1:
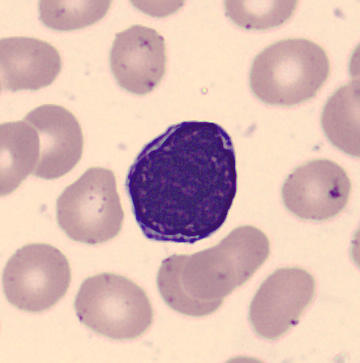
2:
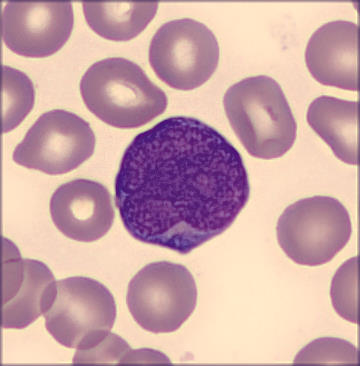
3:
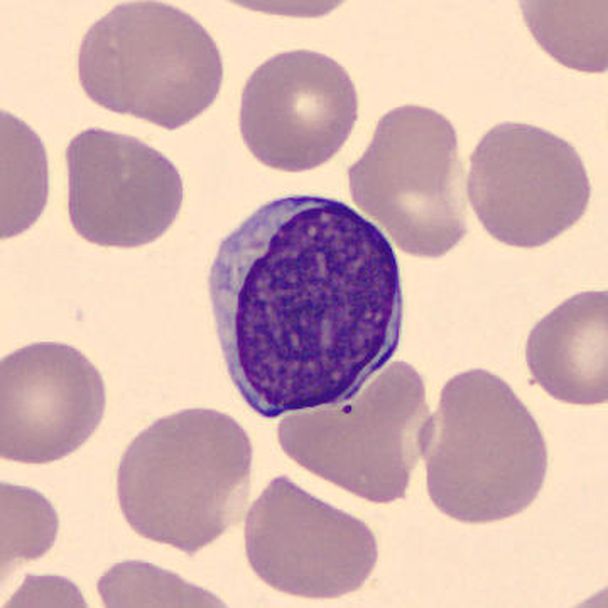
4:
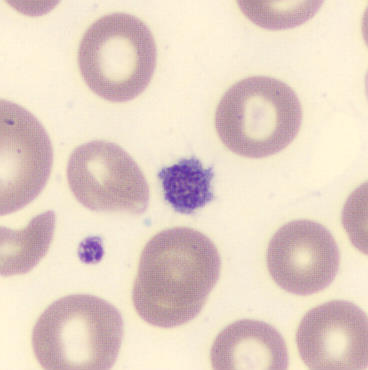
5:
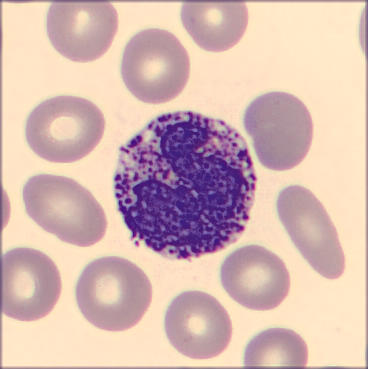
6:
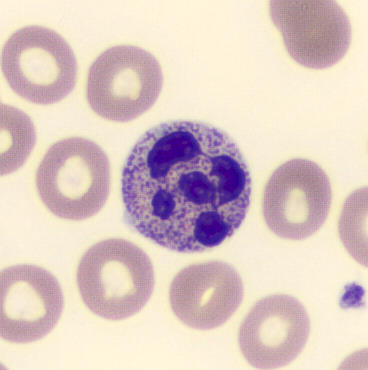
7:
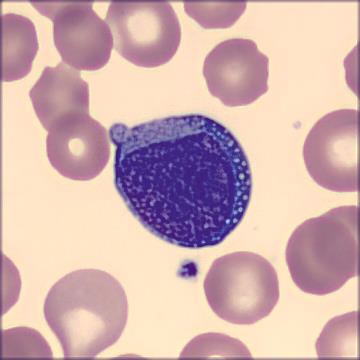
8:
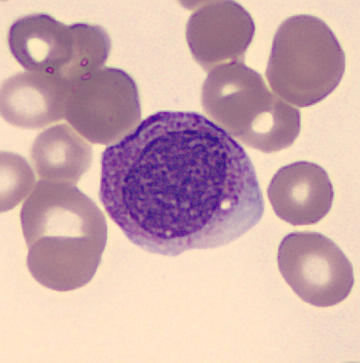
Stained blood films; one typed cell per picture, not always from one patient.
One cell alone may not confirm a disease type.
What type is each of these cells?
1: Sézary cell
2: acute promyelocytic leukemia (AML-M3) cell
3: marginal zone lymphoma cell
4: giant platelet
5: basophil
6: neutrophil
7: lymphoblast
8: acute promyelocytic leukemia (AML-M3) cell